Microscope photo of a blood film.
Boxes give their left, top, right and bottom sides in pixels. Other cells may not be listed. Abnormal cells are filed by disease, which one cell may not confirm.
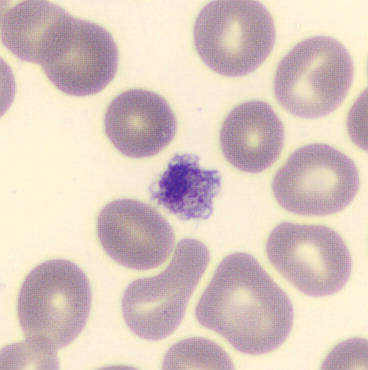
left=144, top=142, right=234, bottom=221: giant platelet